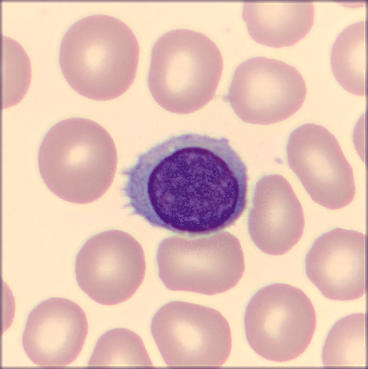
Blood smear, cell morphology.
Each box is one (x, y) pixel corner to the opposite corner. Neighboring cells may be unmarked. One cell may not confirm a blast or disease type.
Lymphocyte: (124, 131) to (248, 235)